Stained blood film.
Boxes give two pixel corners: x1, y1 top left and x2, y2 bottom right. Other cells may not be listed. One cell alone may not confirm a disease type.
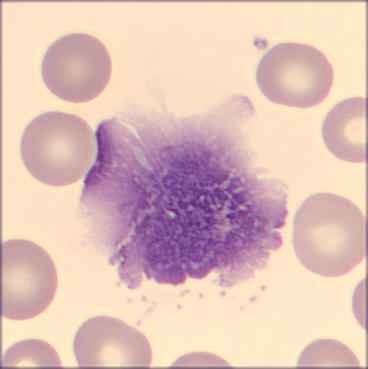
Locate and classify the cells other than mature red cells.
Lysed cell: x1=76 y1=107 x2=285 y2=289